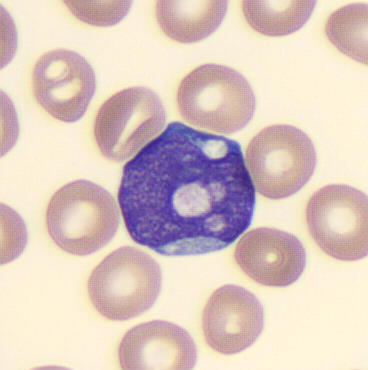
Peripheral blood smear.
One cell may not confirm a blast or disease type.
This is an undifferentiated blast.